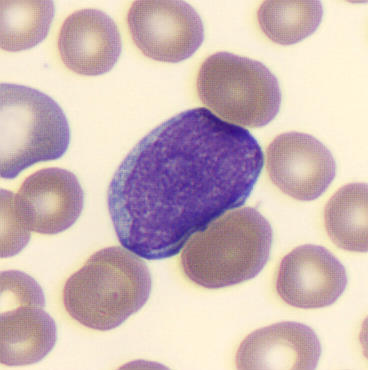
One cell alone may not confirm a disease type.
Blood smear, cell morphology.
Myeloblast.